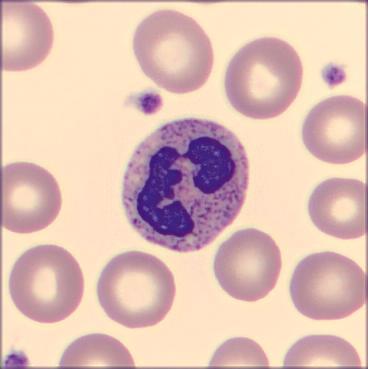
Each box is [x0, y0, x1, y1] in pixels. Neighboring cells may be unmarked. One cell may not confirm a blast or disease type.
Stained blood film.
Neutrophil: [120, 116, 250, 253]